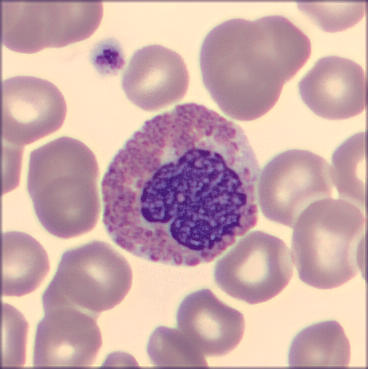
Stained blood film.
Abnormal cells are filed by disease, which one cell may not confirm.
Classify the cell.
This is an eosinophil.